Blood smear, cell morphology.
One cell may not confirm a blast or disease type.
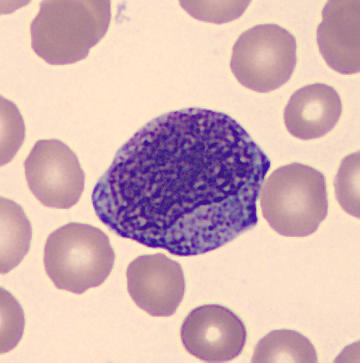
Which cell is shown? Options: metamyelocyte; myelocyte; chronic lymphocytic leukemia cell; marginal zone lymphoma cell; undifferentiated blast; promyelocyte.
This is a promyelocyte.